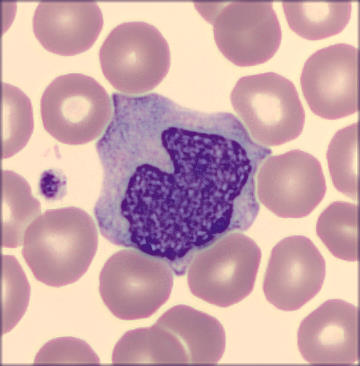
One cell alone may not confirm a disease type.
Microscope photo of a blood film.
Classified as a monocyte.